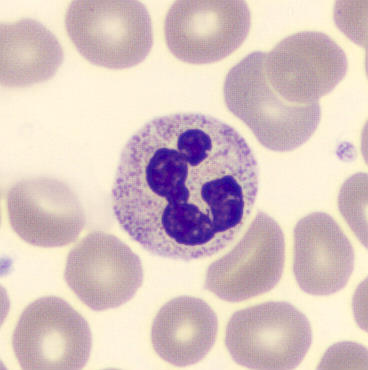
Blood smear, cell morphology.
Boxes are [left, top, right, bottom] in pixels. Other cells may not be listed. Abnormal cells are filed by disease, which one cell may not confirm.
[110, 109, 260, 263]: neutrophil